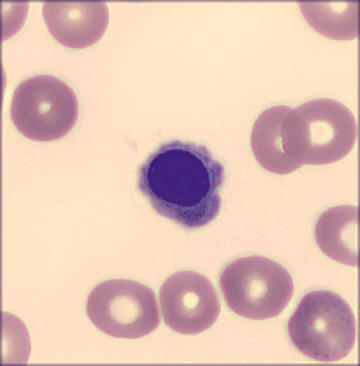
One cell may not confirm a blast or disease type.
Microscope photo of a blood film.
Cell type: erythroblast.